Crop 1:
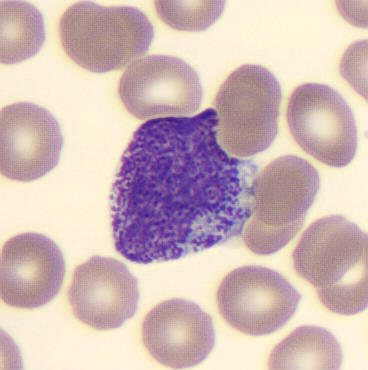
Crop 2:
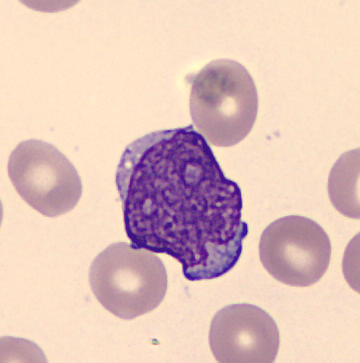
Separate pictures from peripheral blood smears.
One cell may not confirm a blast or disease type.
Crop 1: promyelocyte
Crop 2: lymphoblast